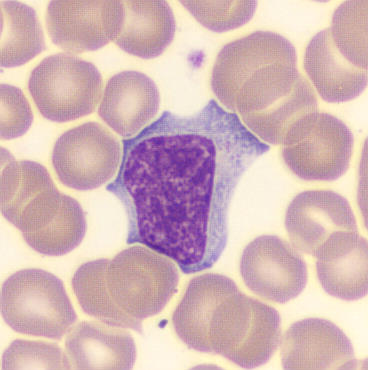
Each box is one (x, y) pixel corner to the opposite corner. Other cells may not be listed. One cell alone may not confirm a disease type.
Peripheral blood smear.
(115, 101) to (268, 277): hyperbasophilic/activated lymphocyte